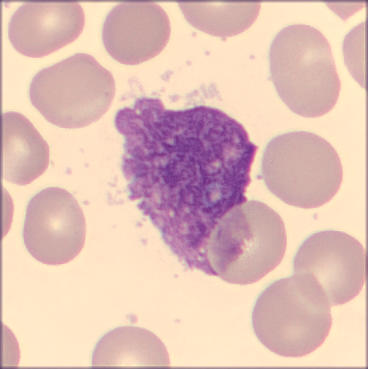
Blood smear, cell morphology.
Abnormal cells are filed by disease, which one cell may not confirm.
Classified as a lysed cell.